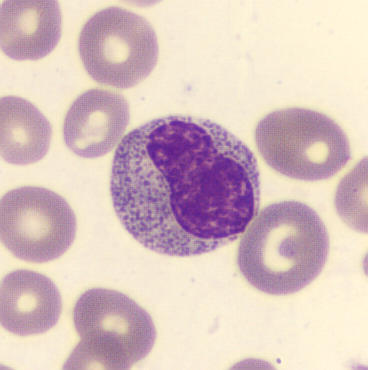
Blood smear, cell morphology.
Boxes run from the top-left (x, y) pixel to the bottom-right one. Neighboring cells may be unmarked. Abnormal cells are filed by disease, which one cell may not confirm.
Metamyelocyte: (107, 113) to (262, 260)